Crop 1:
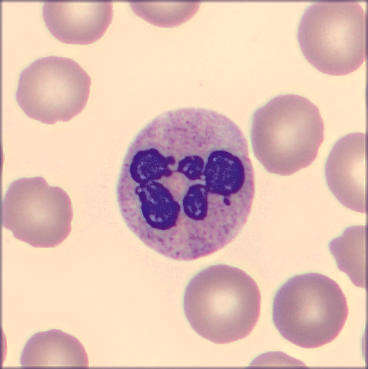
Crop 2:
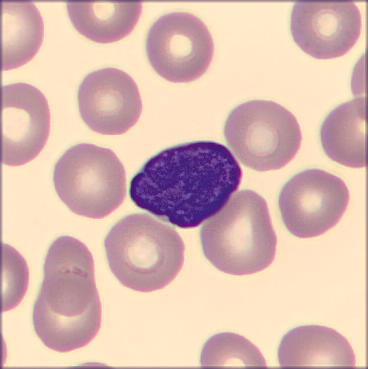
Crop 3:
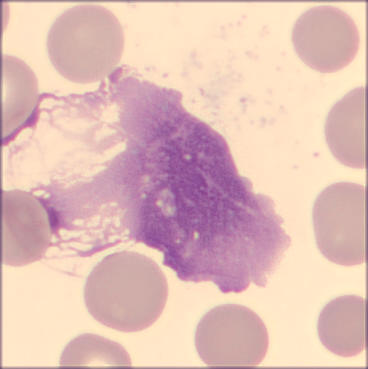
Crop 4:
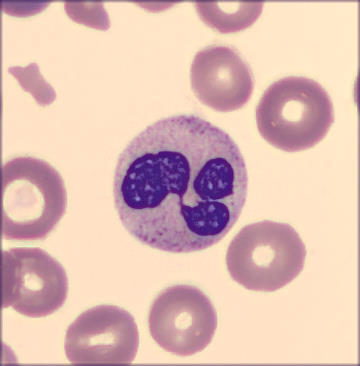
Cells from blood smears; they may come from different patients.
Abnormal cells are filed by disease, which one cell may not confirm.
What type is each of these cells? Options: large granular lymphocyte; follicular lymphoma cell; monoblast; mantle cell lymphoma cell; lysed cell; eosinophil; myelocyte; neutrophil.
Crop 1: neutrophil
Crop 2: follicular lymphoma cell
Crop 3: lysed cell
Crop 4: neutrophil